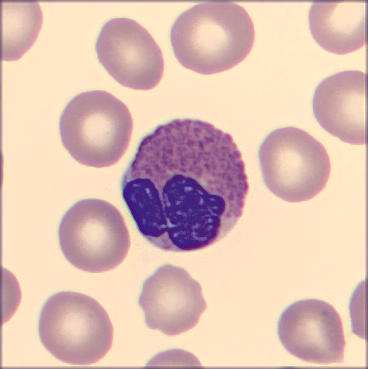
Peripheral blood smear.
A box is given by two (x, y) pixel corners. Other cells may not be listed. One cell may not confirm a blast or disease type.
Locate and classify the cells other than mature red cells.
Eosinophil: (119, 117)-(249, 255)